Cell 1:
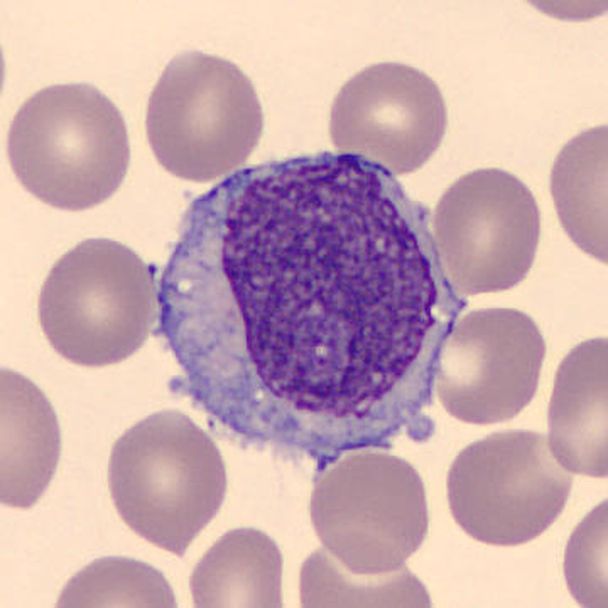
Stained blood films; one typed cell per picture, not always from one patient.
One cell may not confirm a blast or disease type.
Marginal zone lymphoma cell.
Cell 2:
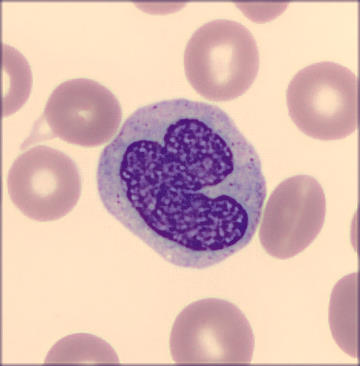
Monocyte.
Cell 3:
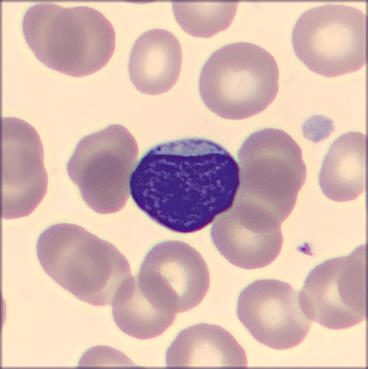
Chronic lymphocytic leukemia cell.
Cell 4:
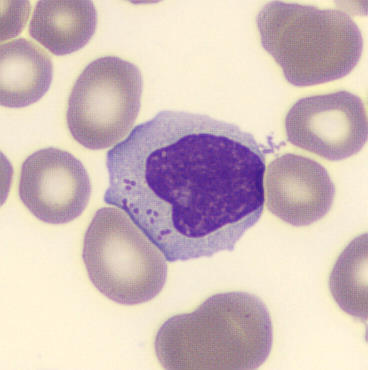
Large granular lymphocyte.